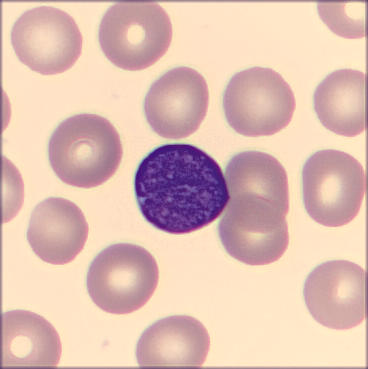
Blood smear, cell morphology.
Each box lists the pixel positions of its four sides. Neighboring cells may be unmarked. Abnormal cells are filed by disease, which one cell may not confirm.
Follicular lymphoma cell: left=130, top=140, right=228, bottom=235